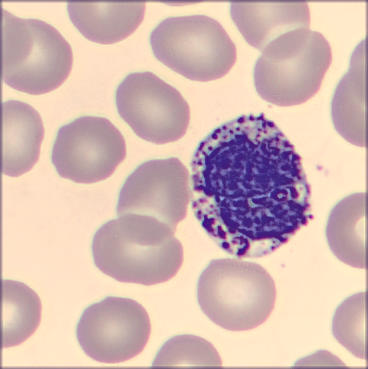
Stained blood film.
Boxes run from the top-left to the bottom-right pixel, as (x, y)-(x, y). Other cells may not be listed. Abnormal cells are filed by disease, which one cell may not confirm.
Basophil: (187, 111)-(311, 259)